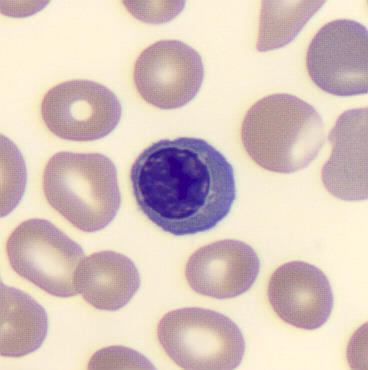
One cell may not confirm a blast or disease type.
Peripheral blood smear.
The cell is an erythroblast.